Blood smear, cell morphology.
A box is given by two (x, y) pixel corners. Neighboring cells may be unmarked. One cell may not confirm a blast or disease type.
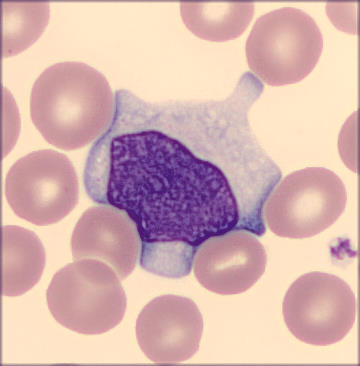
(86, 49)-(275, 237): hyperbasophilic/activated lymphocyte